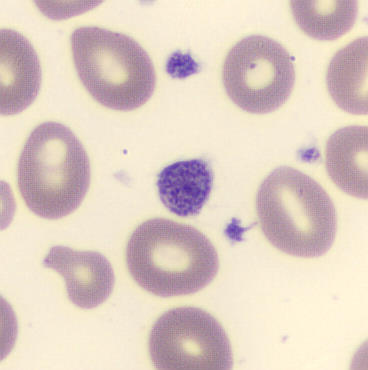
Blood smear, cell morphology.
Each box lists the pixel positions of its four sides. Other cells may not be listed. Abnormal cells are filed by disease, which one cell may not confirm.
Giant platelet: left=156, top=156, right=216, bottom=217